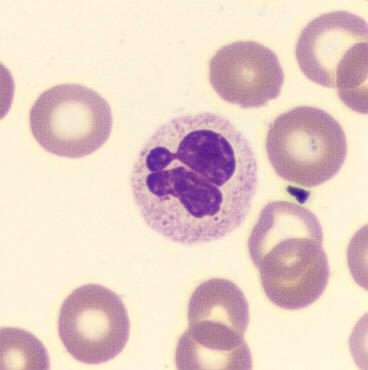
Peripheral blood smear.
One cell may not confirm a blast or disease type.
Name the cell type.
This is a neutrophil.